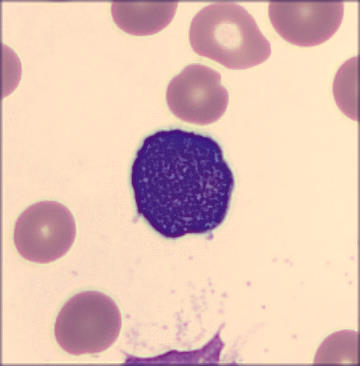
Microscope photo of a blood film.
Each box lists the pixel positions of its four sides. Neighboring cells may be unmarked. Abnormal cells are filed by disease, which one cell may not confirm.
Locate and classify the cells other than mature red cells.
Lymphoblast: left=128, top=124, right=236, bottom=240